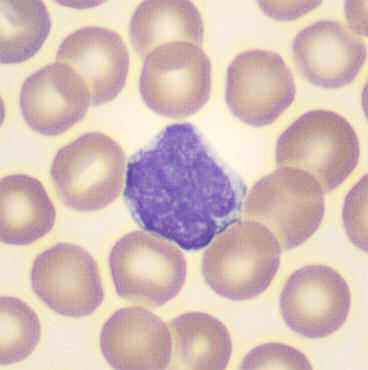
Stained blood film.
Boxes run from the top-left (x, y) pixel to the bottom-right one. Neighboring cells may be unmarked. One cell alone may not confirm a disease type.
(119, 115) to (245, 253): chronic lymphocytic leukemia cell